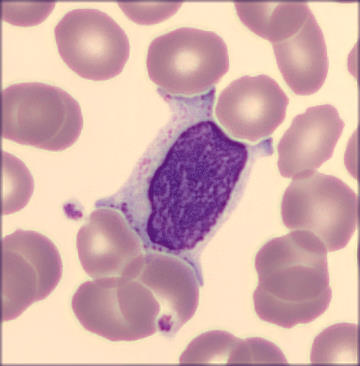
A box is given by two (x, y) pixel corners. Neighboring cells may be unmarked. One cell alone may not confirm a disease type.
Microscope photo of a blood film.
Large granular lymphocyte: (122, 109)-(252, 258)